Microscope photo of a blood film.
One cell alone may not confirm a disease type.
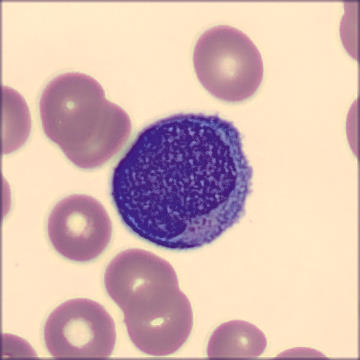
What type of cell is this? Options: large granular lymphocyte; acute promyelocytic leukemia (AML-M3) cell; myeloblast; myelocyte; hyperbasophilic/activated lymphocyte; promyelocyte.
The cell is an acute promyelocytic leukemia (AML-M3) cell.